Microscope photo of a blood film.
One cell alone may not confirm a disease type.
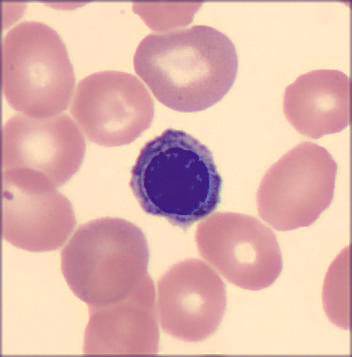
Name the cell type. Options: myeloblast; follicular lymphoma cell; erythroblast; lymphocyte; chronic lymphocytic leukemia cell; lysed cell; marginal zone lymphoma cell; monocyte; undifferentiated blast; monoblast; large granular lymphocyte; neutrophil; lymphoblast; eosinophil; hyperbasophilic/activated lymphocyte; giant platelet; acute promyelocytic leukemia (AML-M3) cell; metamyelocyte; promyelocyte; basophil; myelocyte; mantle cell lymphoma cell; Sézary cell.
Erythroblast.